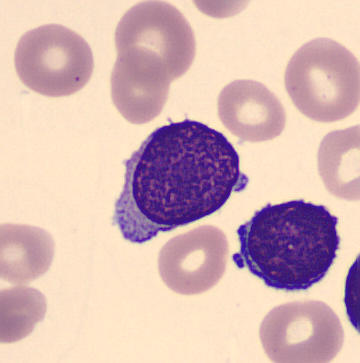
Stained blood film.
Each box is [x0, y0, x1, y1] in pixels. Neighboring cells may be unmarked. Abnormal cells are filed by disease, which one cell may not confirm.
[114, 116, 240, 244]: lymphoblast